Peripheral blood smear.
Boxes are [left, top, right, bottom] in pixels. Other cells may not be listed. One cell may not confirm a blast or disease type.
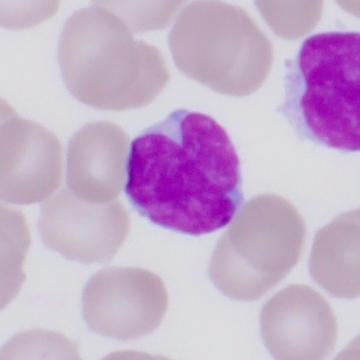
Follicular lymphoma cell: [124, 106, 244, 236]
Follicular lymphoma cell: [276, 19, 360, 161]